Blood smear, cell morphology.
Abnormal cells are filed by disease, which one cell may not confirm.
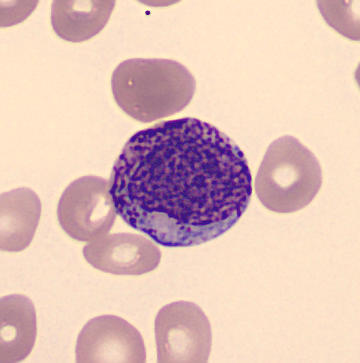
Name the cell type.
This is a promyelocyte.